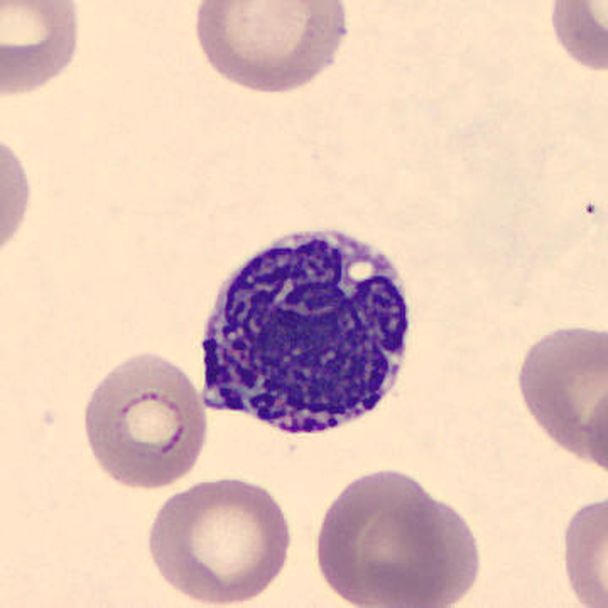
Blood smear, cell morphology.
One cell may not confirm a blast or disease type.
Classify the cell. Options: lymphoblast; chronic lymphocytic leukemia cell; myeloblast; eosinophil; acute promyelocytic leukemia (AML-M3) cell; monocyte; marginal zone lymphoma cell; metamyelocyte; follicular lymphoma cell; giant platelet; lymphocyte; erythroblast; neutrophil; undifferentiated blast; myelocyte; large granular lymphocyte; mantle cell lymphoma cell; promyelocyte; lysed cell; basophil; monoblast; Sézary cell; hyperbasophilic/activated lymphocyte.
Large granular lymphocyte.